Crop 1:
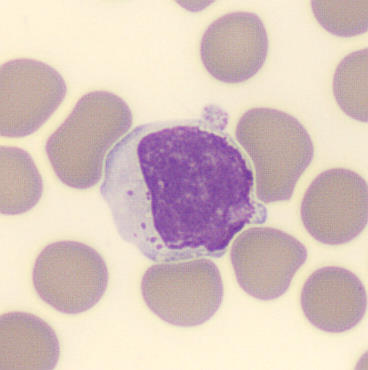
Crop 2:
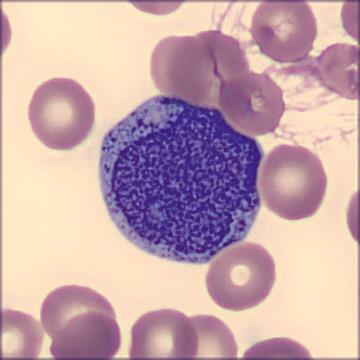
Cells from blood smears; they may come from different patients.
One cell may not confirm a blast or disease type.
Crop 1: large granular lymphocyte
Crop 2: acute promyelocytic leukemia (AML-M3) cell